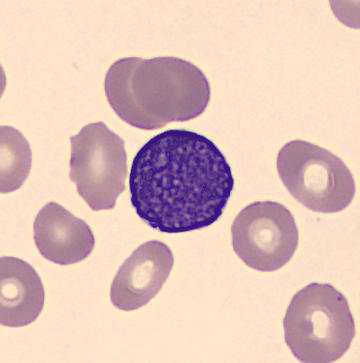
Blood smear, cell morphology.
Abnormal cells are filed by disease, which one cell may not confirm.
Classified as a lymphoblast.